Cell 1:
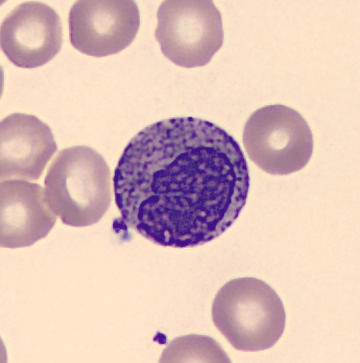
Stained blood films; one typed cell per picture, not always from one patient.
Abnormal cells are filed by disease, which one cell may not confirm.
Metamyelocyte.
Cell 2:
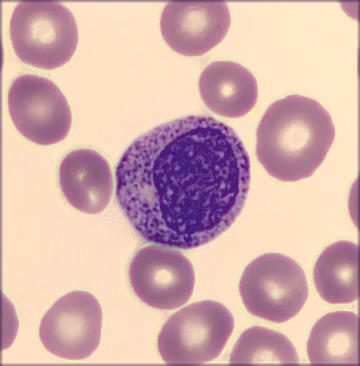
Myelocyte.
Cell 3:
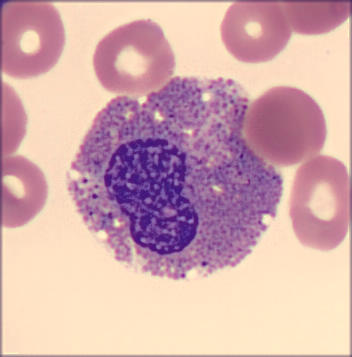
Eosinophil.